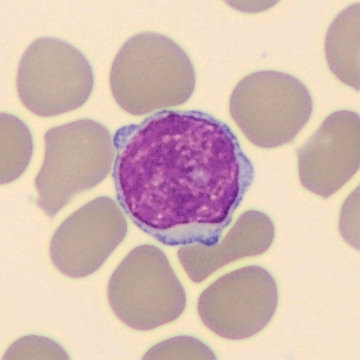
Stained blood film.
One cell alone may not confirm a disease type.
Chronic lymphocytic leukemia cell.